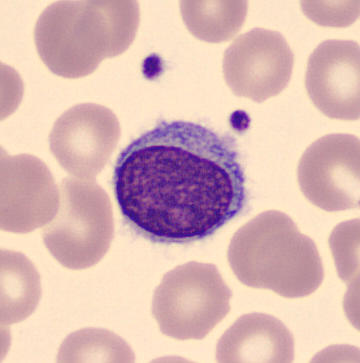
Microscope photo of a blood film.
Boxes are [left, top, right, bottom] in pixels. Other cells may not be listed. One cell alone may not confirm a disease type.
[112, 115, 247, 247]: marginal zone lymphoma cell